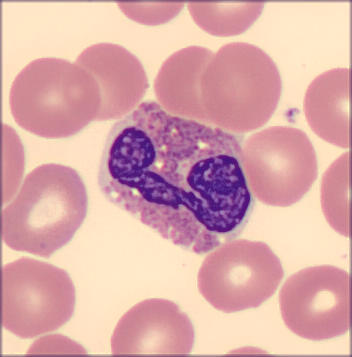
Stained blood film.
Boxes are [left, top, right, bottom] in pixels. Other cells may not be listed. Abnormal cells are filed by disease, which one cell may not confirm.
Eosinophil: [98, 99, 252, 255]